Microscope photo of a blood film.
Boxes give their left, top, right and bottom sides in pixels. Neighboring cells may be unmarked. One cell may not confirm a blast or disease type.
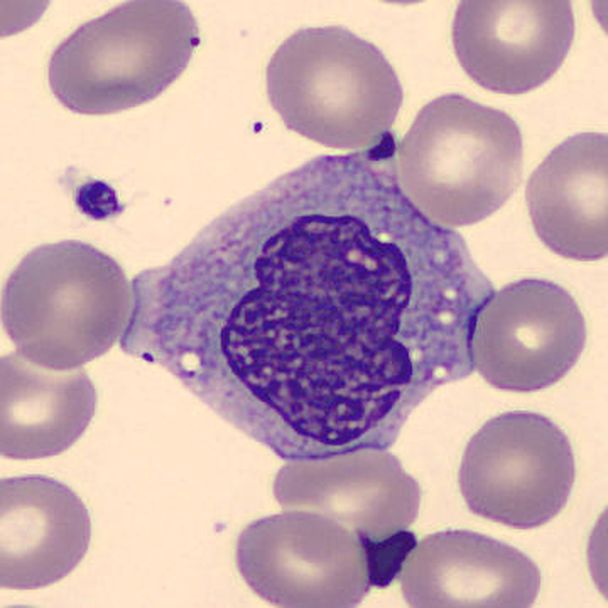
Monocyte: left=138, top=139, right=486, bottom=465